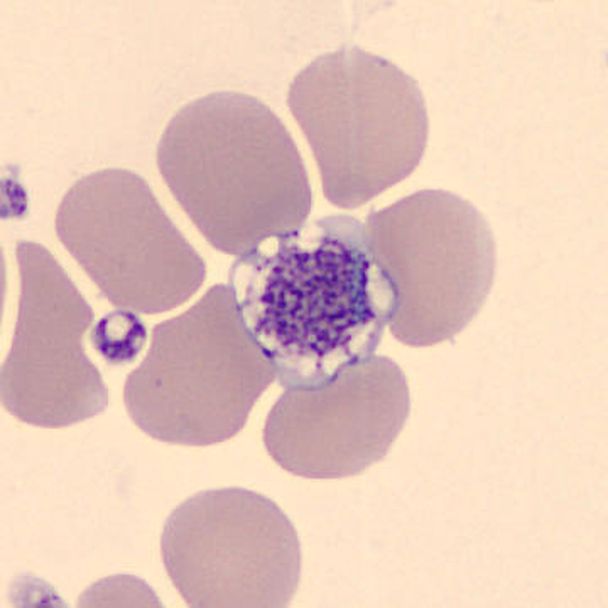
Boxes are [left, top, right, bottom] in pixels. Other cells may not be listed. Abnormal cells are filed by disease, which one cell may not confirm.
Peripheral blood smear.
Giant platelet: [234, 211, 382, 391]